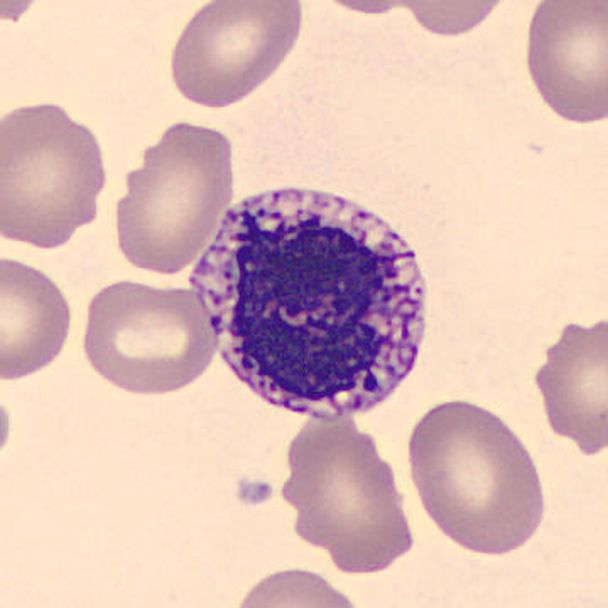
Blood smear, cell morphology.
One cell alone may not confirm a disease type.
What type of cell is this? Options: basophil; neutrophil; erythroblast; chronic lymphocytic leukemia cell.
Basophil.